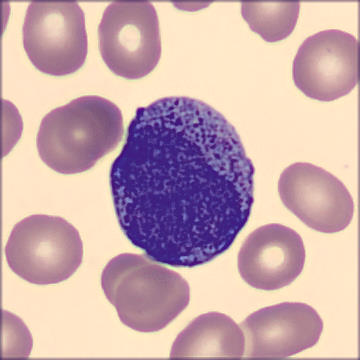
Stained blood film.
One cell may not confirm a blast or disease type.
Acute promyelocytic leukemia (AML-M3) cell.